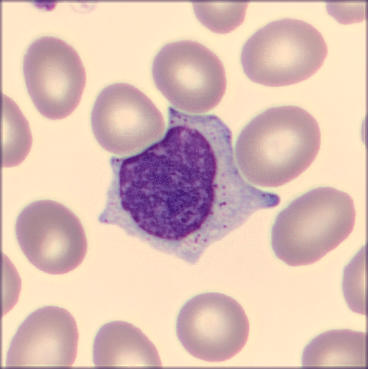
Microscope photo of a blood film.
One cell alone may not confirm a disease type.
This is a large granular lymphocyte.